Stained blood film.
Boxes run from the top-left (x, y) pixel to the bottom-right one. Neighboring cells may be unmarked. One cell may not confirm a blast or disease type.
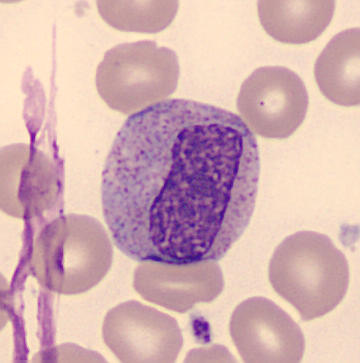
Metamyelocyte: (99, 96) to (261, 269)